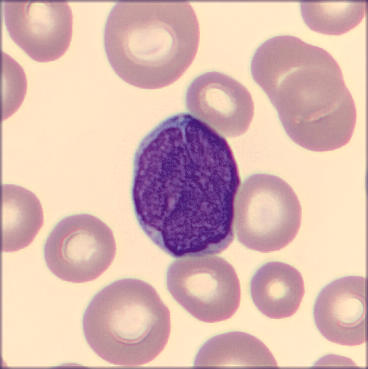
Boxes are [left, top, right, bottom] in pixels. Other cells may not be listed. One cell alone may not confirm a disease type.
Blood smear, cell morphology.
[128, 112, 242, 259]: lymphoblast